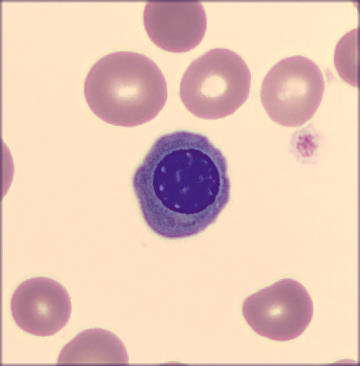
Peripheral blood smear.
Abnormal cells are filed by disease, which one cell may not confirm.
Cell type: erythroblast.